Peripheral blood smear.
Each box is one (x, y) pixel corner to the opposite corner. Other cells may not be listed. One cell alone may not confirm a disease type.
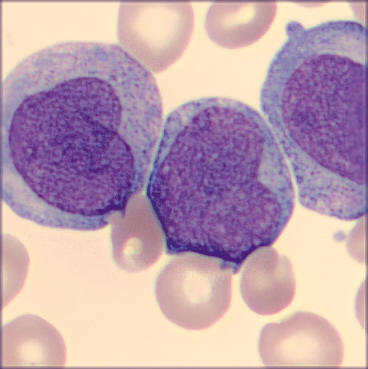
(2, 43) to (164, 231): monoblast
(143, 93) to (295, 275): monoblast
(253, 24) to (368, 215): monoblast
3 cells are marked: monoblast (3).